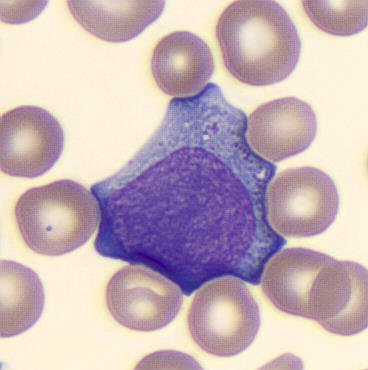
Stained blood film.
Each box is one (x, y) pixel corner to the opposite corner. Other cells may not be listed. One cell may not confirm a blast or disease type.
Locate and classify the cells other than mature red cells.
Myeloblast: (87, 82) to (286, 297)